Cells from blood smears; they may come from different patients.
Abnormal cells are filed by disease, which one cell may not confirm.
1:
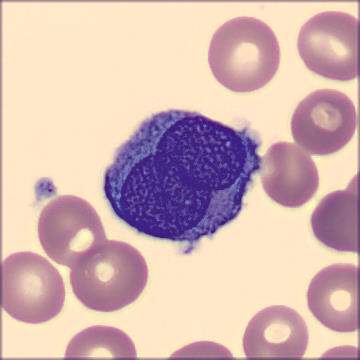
Acute promyelocytic leukemia (AML-M3) cell.
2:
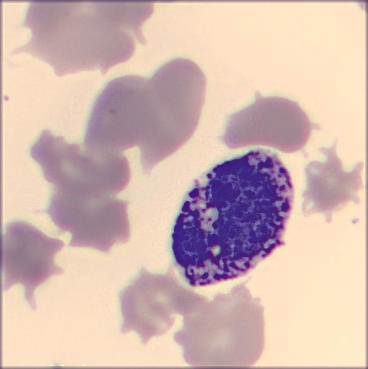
Basophil.
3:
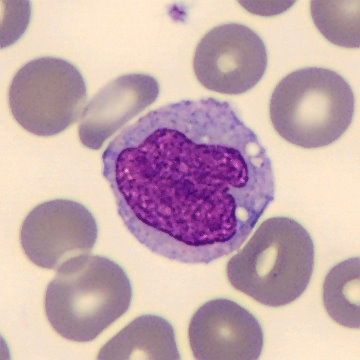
Monocyte.
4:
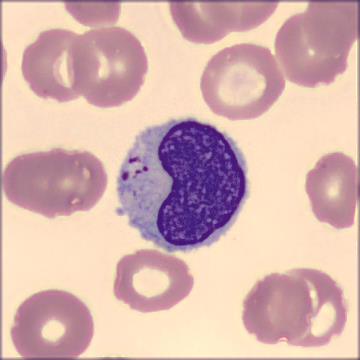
Large granular lymphocyte.
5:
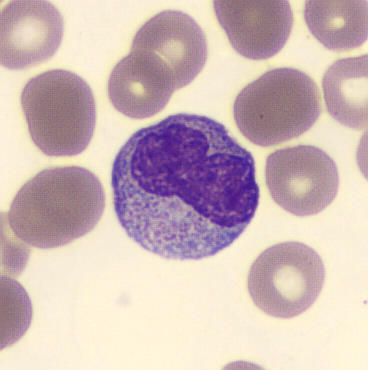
Metamyelocyte.
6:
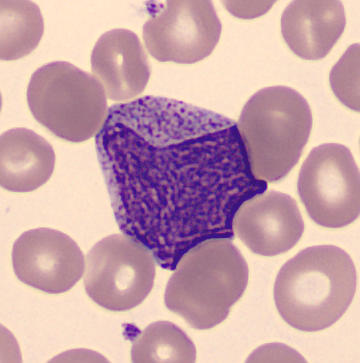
Myelocyte.